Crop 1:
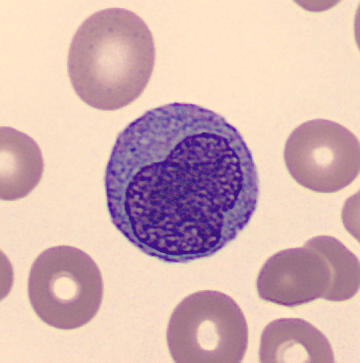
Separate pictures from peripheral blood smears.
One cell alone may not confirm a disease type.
Monoblast.
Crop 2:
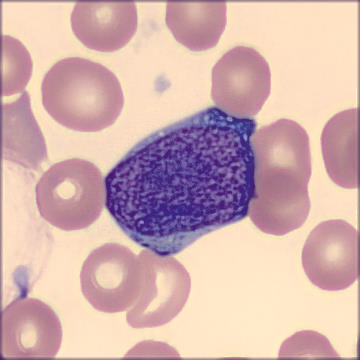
Lymphoblast.
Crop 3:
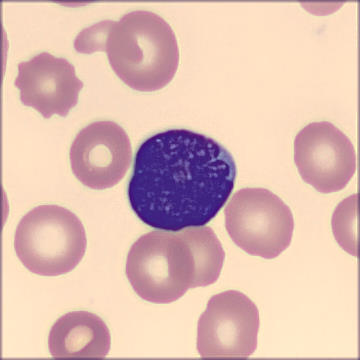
Undifferentiated blast.